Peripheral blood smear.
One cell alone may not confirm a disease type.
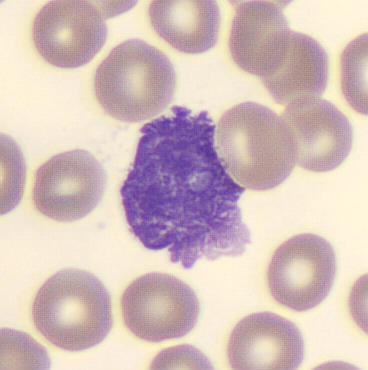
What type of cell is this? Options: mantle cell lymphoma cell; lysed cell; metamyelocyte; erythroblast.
This is a lysed cell.